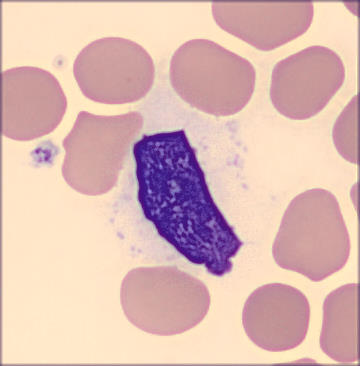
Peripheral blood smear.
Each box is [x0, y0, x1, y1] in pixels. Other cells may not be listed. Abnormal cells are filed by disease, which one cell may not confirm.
Lysed cell: [129, 126, 241, 277]